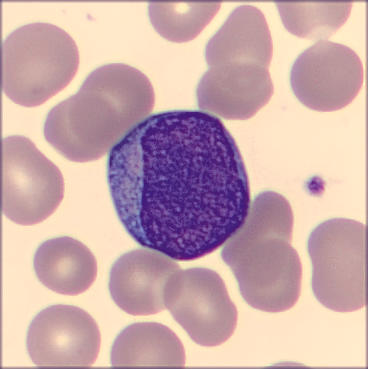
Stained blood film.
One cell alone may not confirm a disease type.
This is a myeloblast.